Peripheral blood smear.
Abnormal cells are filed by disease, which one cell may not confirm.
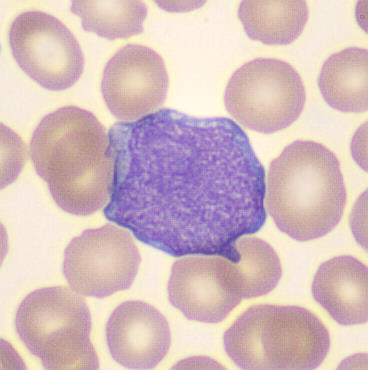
This is a myeloblast.